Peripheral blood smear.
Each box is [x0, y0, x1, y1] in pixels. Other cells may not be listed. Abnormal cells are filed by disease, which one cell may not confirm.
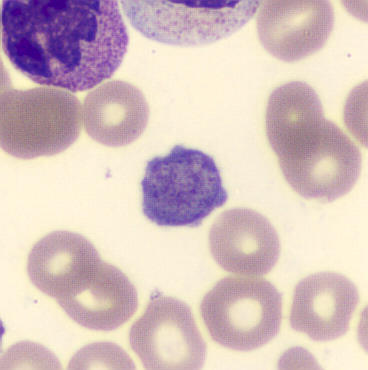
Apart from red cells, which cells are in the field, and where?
Neutrophil: [0, 0, 117, 97]
Giant platelet: [137, 141, 227, 230]